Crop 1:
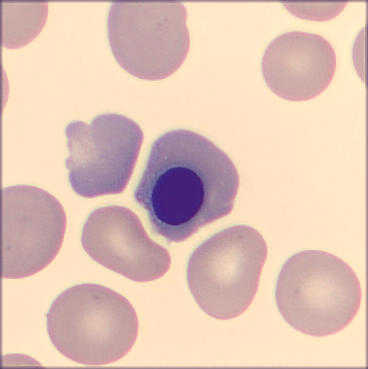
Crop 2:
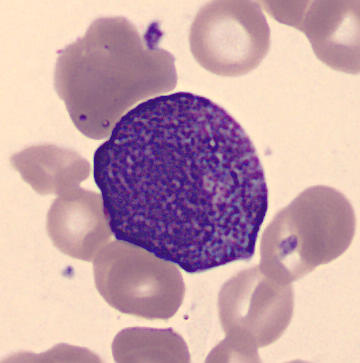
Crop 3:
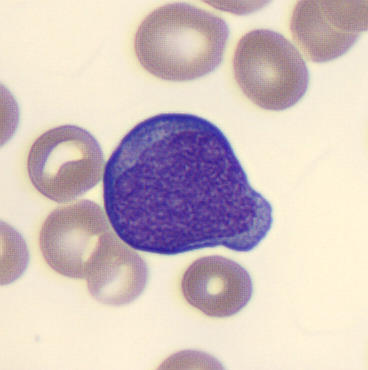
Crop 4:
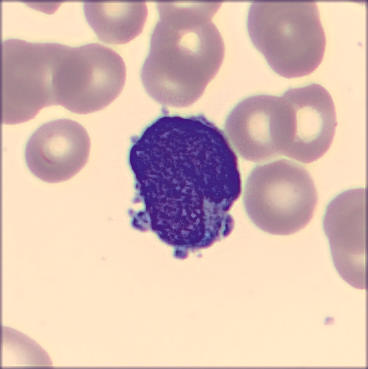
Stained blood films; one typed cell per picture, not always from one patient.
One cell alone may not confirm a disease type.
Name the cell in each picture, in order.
Crop 1: erythroblast
Crop 2: promyelocyte
Crop 3: myeloblast
Crop 4: acute promyelocytic leukemia (AML-M3) cell